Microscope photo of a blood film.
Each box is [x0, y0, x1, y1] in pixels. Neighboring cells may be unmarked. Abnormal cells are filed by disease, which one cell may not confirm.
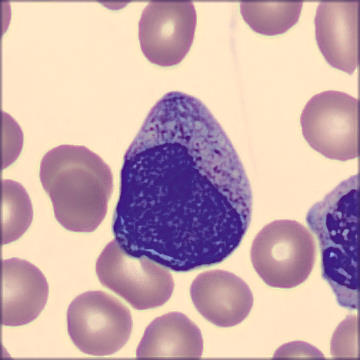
Acute promyelocytic leukemia (AML-M3) cell: [111, 91, 255, 272]